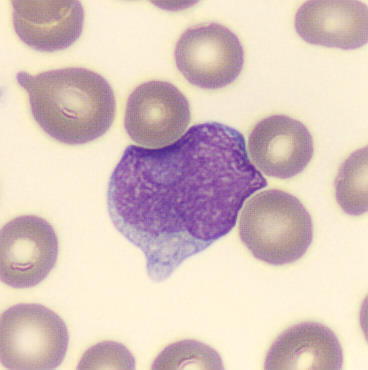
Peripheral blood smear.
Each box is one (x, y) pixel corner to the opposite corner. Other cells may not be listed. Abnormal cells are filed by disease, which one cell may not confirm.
Undifferentiated blast: (103, 119) to (266, 285)